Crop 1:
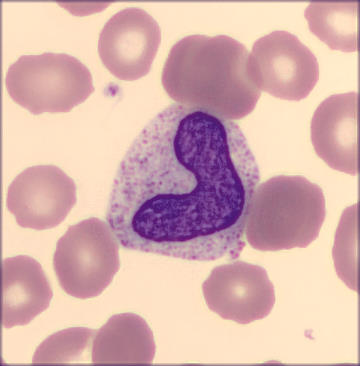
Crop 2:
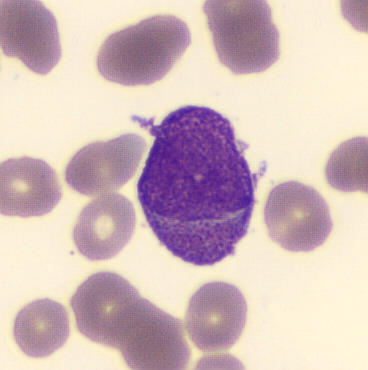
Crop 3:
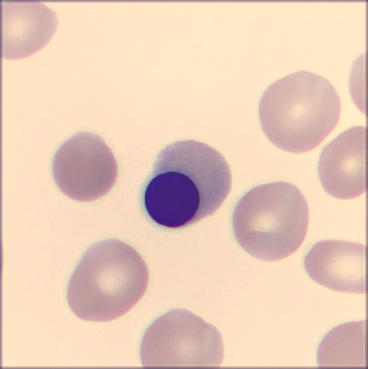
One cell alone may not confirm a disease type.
Separate pictures from peripheral blood smears.
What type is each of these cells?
Crop 1: neutrophil
Crop 2: acute promyelocytic leukemia (AML-M3) cell
Crop 3: erythroblast